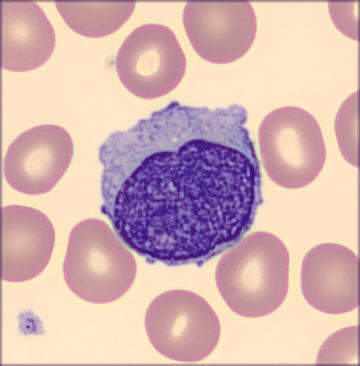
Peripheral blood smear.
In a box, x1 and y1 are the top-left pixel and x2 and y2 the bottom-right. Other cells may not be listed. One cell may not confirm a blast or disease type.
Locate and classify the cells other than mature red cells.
Marginal zone lymphoma cell: x1=95 y1=100 x2=264 y2=268